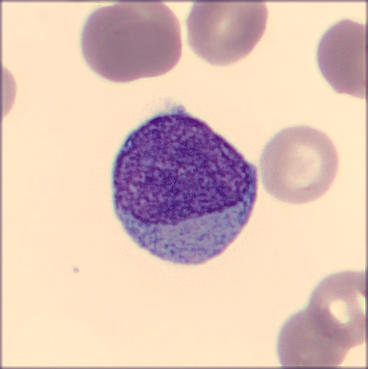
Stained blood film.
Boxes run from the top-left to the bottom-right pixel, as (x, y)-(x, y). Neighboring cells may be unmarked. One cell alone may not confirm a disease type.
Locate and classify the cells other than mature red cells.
Myeloblast: (107, 107)-(258, 267)